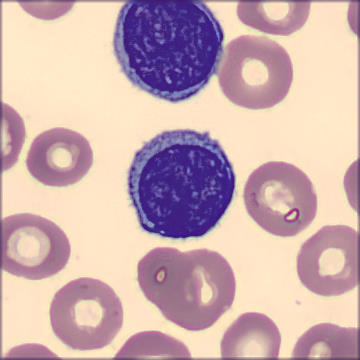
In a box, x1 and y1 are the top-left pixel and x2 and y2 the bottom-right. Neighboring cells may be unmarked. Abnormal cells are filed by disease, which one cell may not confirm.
Microscope photo of a blood film.
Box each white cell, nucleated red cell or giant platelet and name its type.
Acute promyelocytic leukemia (AML-M3) cell: x1=111 y1=0 x2=225 y2=88
Lymphocyte: x1=126 y1=125 x2=237 y2=241